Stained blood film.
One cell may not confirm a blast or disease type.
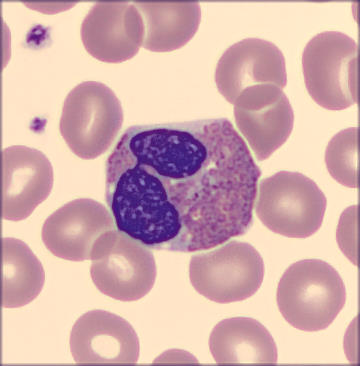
This is an eosinophil.